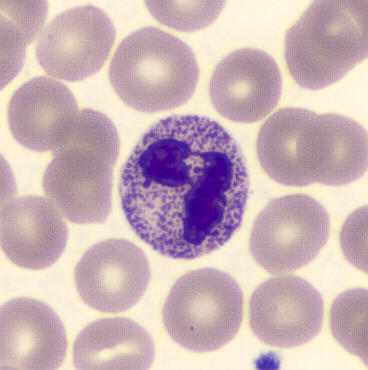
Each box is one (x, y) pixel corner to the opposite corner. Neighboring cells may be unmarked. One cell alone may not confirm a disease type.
Microscope photo of a blood film.
(117, 112) to (254, 262): neutrophil